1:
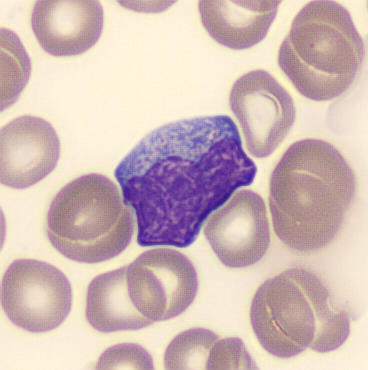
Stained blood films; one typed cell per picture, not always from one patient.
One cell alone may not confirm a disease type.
Hyperbasophilic/activated lymphocyte.
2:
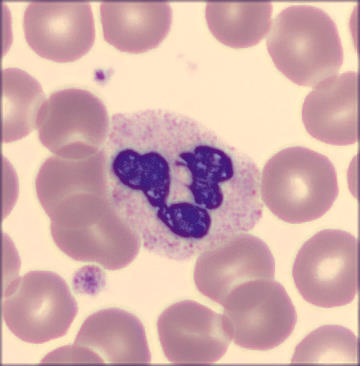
Neutrophil.
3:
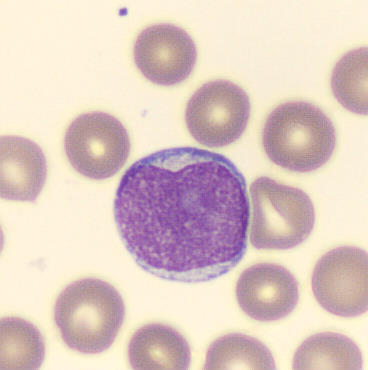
Undifferentiated blast.
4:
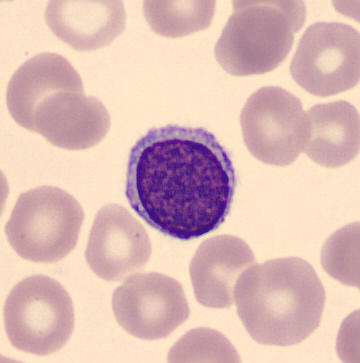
Marginal zone lymphoma cell.
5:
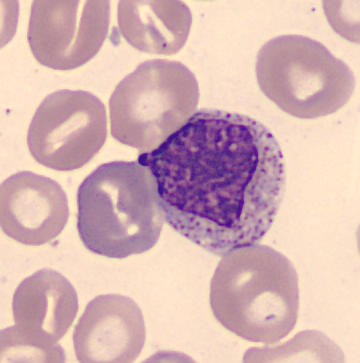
Myelocyte.
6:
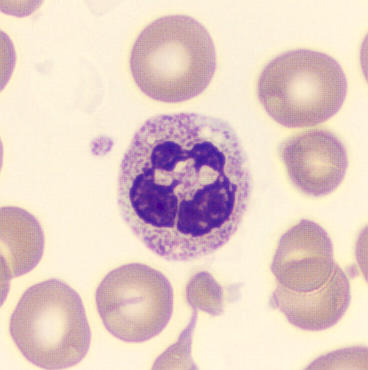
Neutrophil.